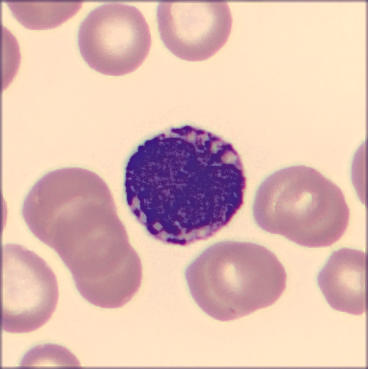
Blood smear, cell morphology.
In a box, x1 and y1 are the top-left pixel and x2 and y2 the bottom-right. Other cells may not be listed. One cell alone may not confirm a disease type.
Basophil: x1=121 y1=123 x2=246 y2=247